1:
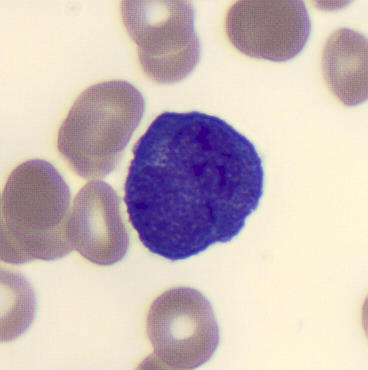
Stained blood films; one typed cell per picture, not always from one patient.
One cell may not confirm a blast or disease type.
Acute promyelocytic leukemia (AML-M3) cell.
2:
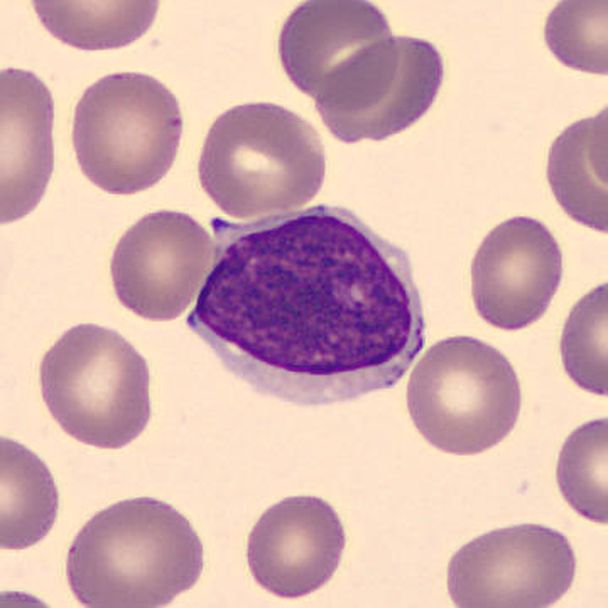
Marginal zone lymphoma cell.
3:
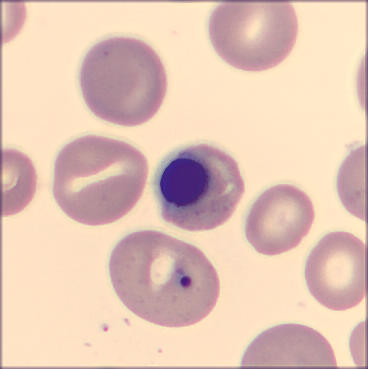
Erythroblast.
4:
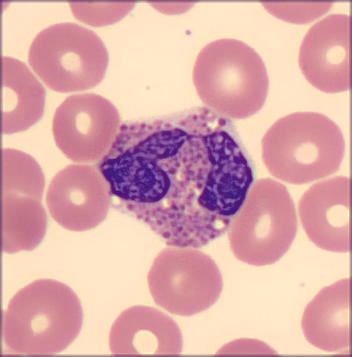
Eosinophil.
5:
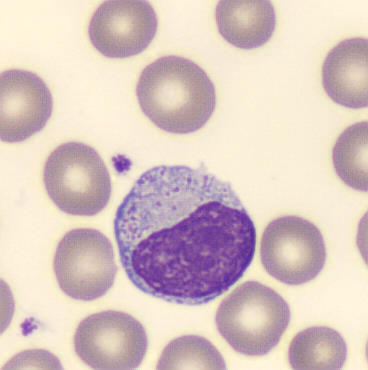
Large granular lymphocyte.
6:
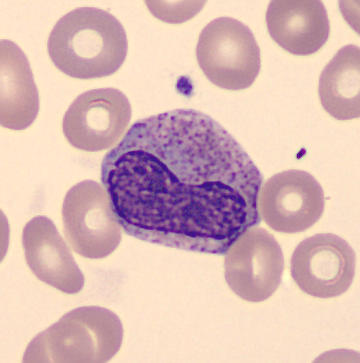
Metamyelocyte.